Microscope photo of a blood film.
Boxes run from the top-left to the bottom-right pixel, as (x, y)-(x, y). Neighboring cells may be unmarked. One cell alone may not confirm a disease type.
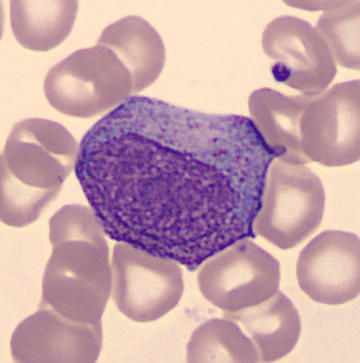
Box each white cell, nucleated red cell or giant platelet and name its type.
Promyelocyte: (74, 93)-(272, 271)